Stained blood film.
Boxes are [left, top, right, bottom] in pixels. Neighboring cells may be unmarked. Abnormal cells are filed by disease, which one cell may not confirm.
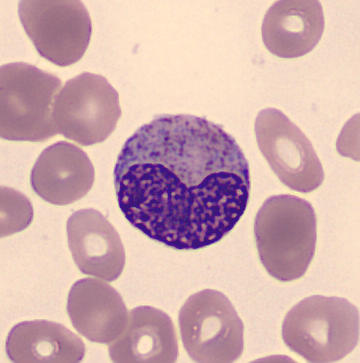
[110, 112, 252, 254]: metamyelocyte